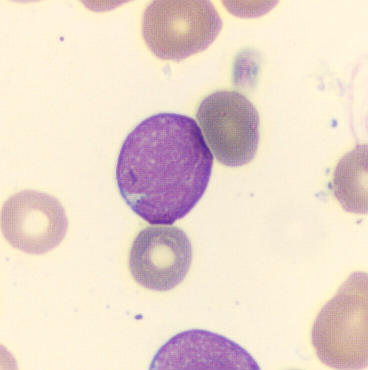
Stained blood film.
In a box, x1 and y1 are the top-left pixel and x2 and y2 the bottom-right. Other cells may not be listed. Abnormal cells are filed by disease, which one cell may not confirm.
x1=114 y1=109 x2=213 y2=225: lymphoblast